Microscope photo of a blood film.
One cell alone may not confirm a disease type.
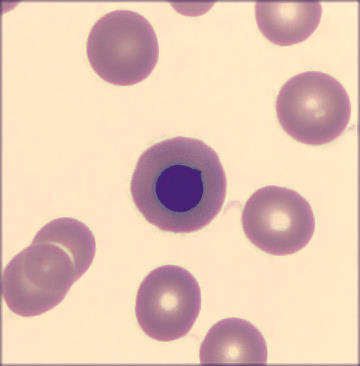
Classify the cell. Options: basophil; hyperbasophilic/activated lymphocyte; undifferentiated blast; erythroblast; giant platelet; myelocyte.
This is an erythroblast.